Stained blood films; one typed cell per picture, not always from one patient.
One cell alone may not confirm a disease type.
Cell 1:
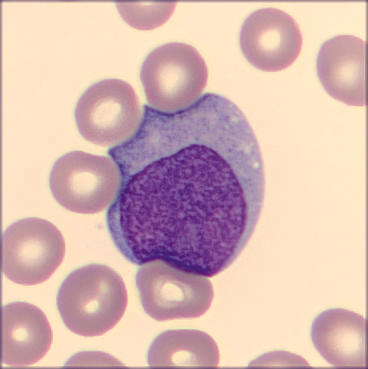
Myeloblast.
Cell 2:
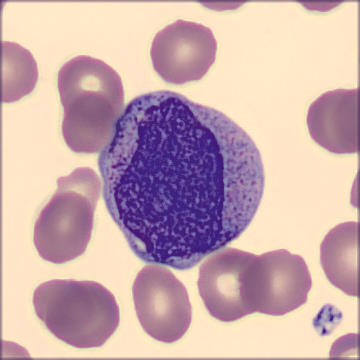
Acute promyelocytic leukemia (AML-M3) cell.
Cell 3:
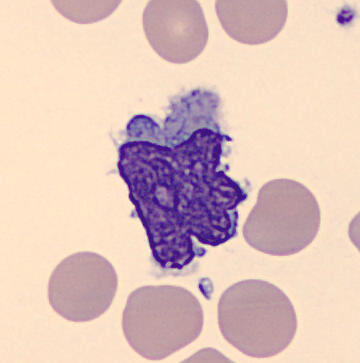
Mantle cell lymphoma cell.
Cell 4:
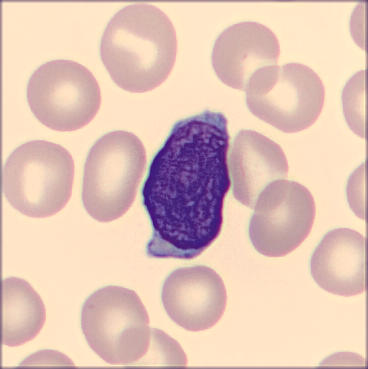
Sézary cell.
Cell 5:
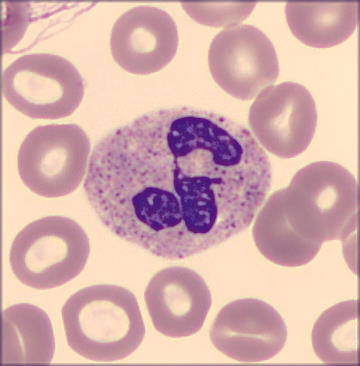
Neutrophil.
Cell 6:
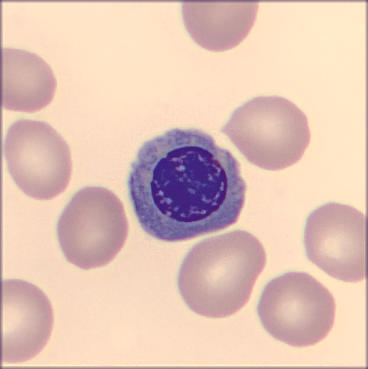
Erythroblast.